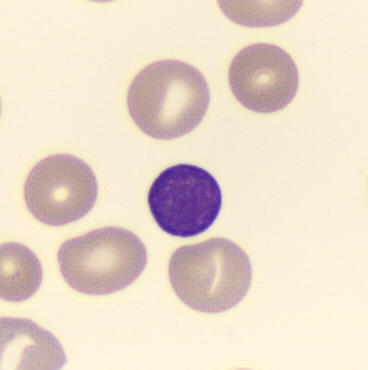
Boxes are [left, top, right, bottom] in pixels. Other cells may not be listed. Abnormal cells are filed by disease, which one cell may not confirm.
Stained blood film.
[145, 161, 224, 239]: follicular lymphoma cell